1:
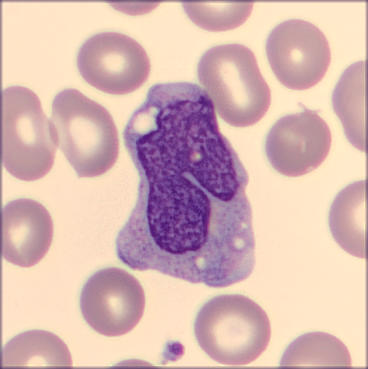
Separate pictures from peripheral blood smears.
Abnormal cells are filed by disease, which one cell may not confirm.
Monocyte.
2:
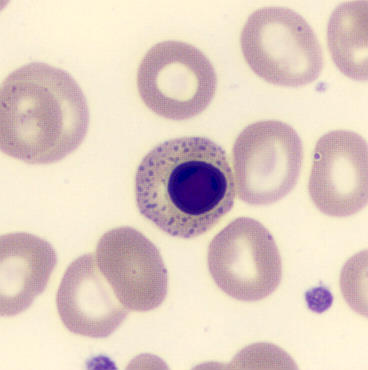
Erythroblast.
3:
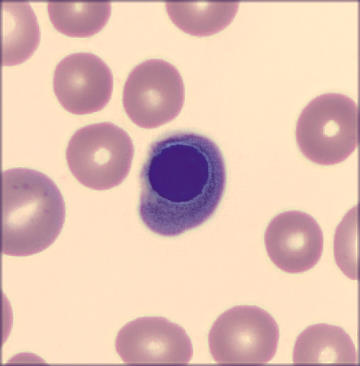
Erythroblast.